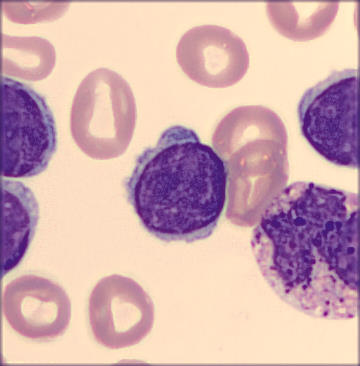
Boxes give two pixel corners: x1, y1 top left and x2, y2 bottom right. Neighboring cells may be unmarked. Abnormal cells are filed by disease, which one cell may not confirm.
Stained blood film.
x1=0 y1=86 x2=60 y2=178: lysed cell
x1=0 y1=188 x2=47 y2=264: chronic lymphocytic leukemia cell
x1=124 y1=123 x2=227 y2=245: chronic lymphocytic leukemia cell
x1=279 y1=60 x2=360 y2=171: chronic lymphocytic leukemia cell
4 cells are marked: chronic lymphocytic leukemia cell (3) and lysed cell (1).